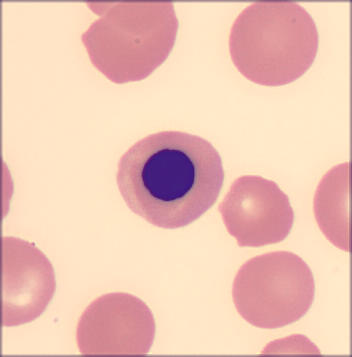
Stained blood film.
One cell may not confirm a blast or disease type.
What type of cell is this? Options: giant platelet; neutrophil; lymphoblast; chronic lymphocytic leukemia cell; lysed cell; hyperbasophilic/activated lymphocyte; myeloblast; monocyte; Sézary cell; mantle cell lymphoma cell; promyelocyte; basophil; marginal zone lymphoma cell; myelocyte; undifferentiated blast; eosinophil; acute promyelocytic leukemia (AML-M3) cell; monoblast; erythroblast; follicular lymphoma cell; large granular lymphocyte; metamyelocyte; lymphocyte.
The cell is an erythroblast.